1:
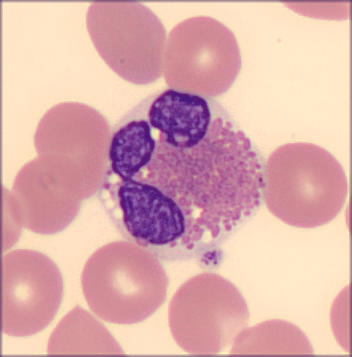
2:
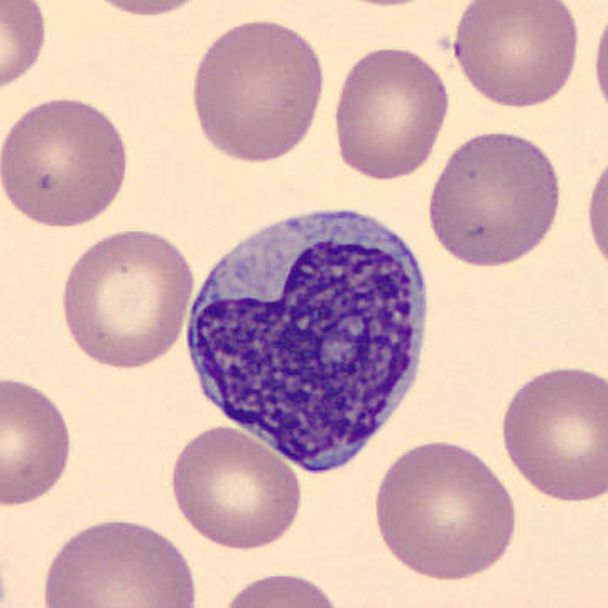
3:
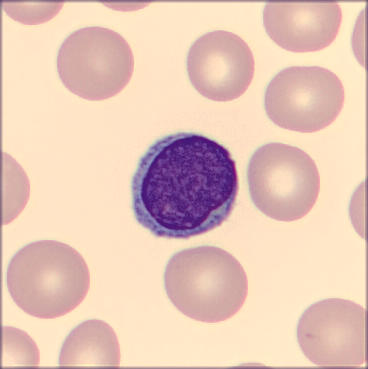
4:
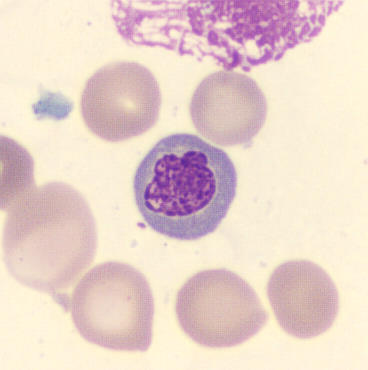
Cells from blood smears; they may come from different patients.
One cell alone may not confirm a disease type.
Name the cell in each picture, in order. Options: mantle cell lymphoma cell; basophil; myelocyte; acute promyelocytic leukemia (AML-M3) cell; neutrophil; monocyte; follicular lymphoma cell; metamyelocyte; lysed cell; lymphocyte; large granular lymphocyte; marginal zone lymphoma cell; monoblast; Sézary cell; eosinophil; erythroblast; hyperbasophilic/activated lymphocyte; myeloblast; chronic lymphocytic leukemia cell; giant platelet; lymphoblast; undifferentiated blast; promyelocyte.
1: eosinophil
2: hyperbasophilic/activated lymphocyte
3: lymphocyte
4: erythroblast